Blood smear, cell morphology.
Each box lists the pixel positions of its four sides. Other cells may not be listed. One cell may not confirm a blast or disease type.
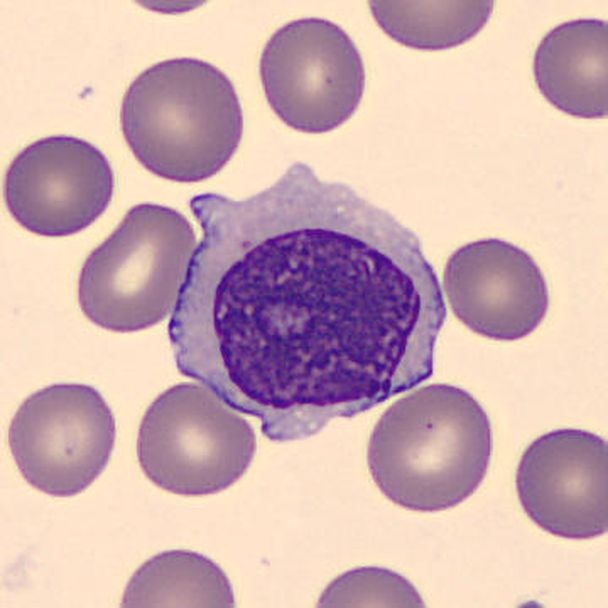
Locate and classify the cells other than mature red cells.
Marginal zone lymphoma cell: left=167, top=167, right=447, bottom=442